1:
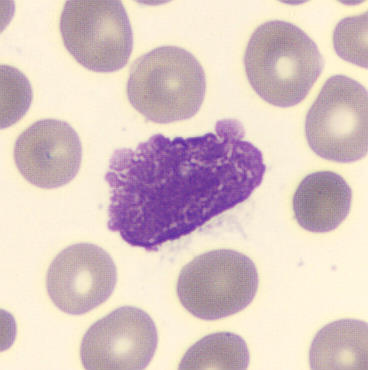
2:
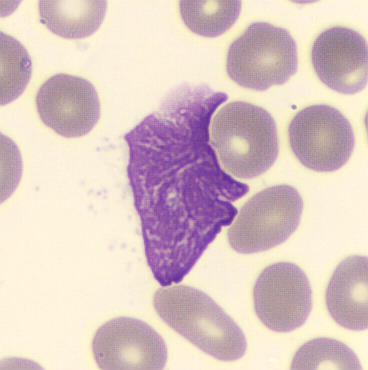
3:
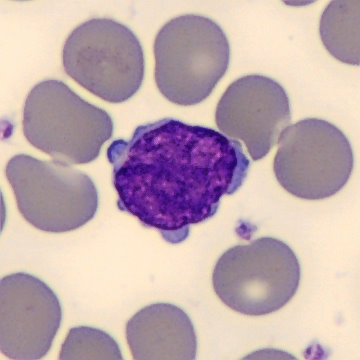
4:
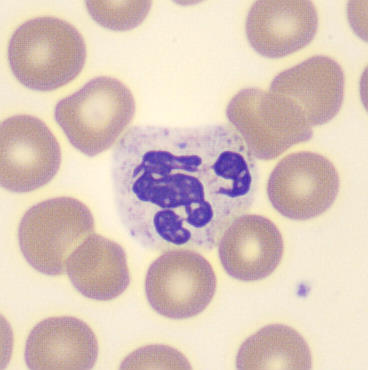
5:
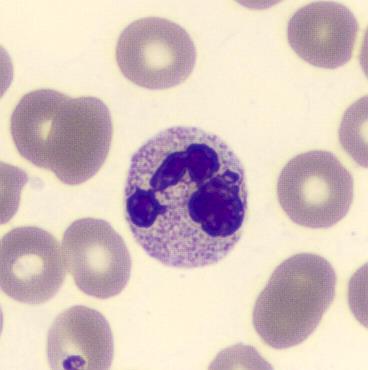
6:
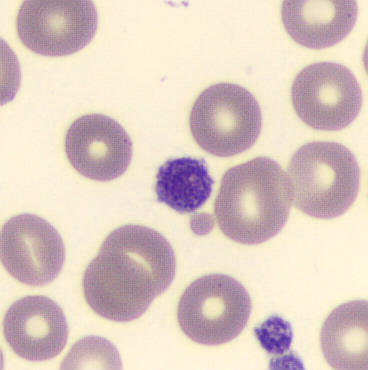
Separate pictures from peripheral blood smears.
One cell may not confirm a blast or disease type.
1: lysed cell
2: lysed cell
3: follicular lymphoma cell
4: neutrophil
5: neutrophil
6: giant platelet